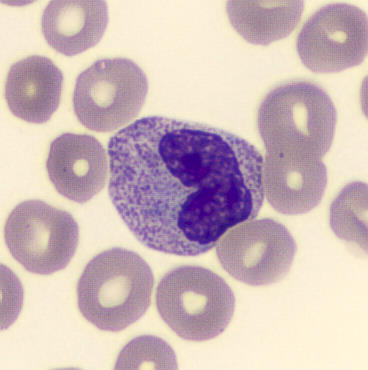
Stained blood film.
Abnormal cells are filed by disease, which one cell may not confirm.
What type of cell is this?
This is a metamyelocyte.